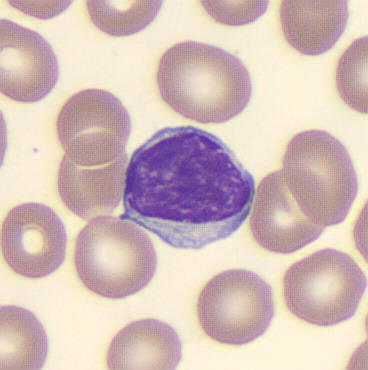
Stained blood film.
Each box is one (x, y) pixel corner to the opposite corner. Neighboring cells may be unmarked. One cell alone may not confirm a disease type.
(120, 121) to (260, 253): chronic lymphocytic leukemia cell